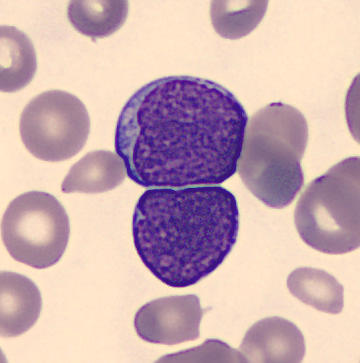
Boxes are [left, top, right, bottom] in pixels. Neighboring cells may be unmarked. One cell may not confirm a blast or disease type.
Microscope photo of a blood film.
Lymphoblast: [113, 72, 249, 190]
Lymphoblast: [129, 184, 241, 289]